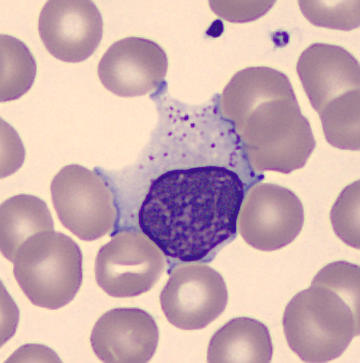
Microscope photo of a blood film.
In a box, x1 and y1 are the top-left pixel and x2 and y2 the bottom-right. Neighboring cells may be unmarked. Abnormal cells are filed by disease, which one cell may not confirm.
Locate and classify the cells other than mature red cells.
Large granular lymphocyte: x1=128 y1=97 x2=253 y2=267